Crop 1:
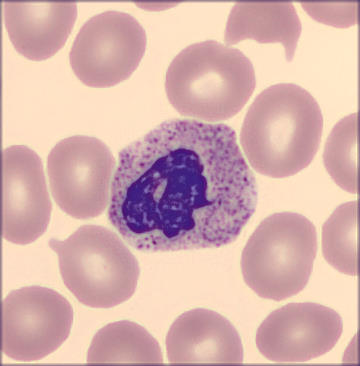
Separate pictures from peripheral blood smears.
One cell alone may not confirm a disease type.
Neutrophil.
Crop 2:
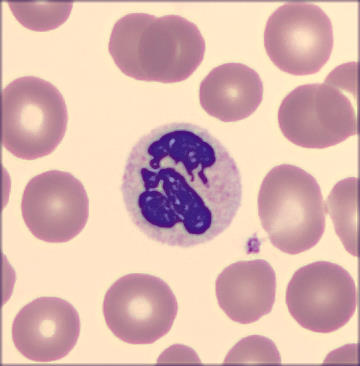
Neutrophil.
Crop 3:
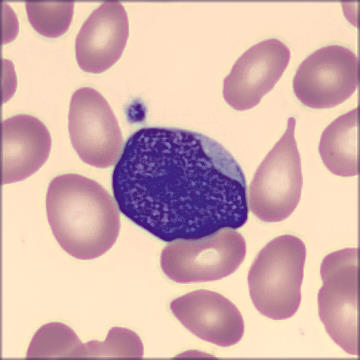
Undifferentiated blast.